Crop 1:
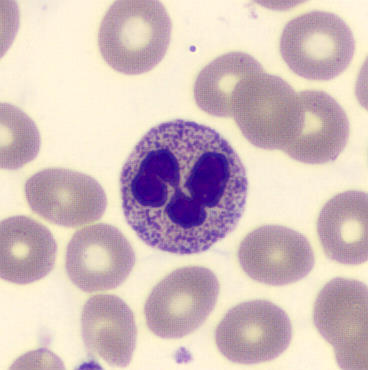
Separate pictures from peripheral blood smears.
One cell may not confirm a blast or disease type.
Neutrophil.
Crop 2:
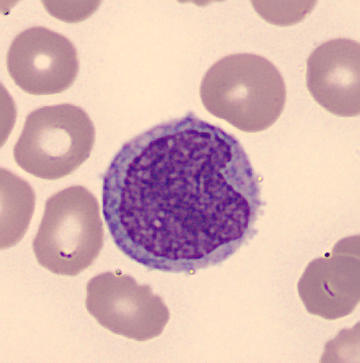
Monoblast.
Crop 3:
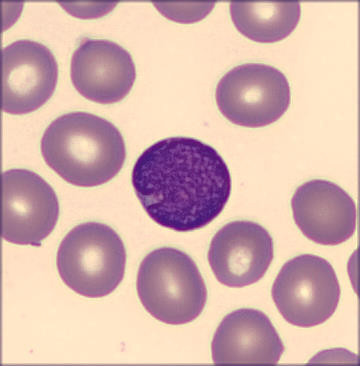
Follicular lymphoma cell.